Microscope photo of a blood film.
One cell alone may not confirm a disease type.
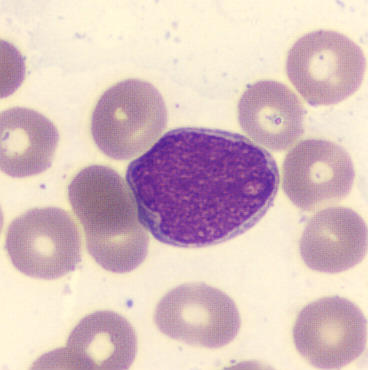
Cell type: myeloblast.